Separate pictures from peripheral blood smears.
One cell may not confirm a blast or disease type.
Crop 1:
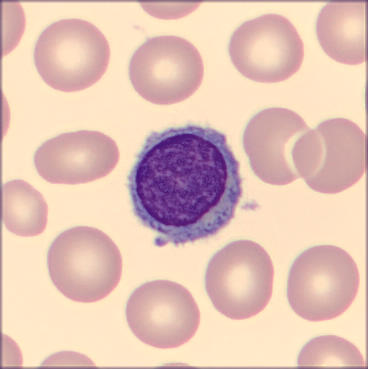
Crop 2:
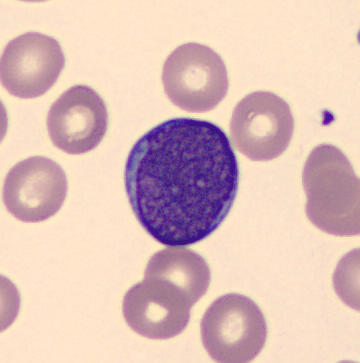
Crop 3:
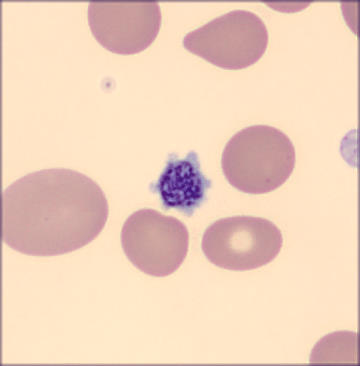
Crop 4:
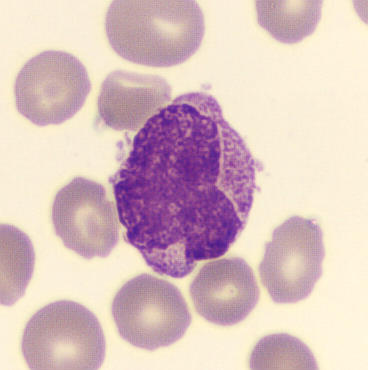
Crop 1: lymphocyte
Crop 2: lymphoblast
Crop 3: giant platelet
Crop 4: acute promyelocytic leukemia (AML-M3) cell